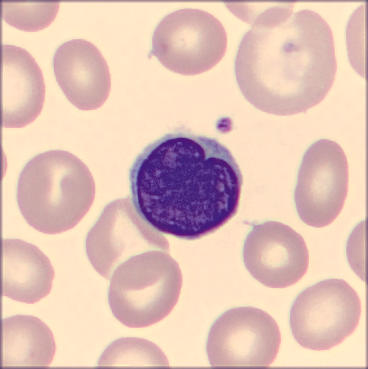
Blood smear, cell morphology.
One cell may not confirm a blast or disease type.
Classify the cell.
This is a Sézary cell.